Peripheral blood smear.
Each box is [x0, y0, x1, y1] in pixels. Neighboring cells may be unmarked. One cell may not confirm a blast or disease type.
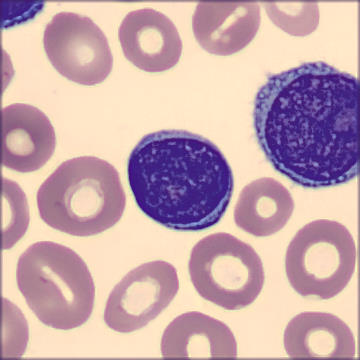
Lymphocyte: [126, 127, 235, 233]